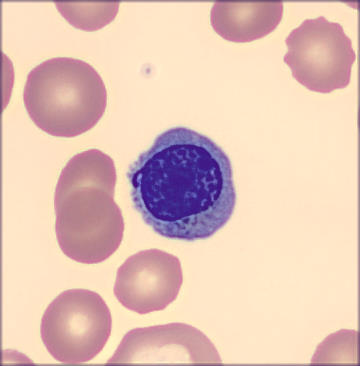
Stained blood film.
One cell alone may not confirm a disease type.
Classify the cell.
Erythroblast.